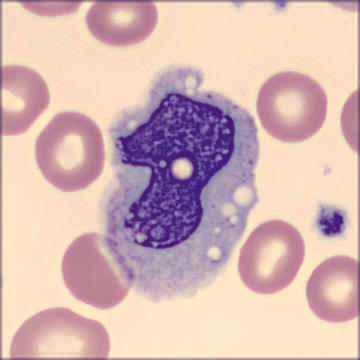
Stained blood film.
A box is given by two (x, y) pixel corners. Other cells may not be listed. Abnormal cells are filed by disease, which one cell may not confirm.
(100, 61)-(262, 306): monocyte